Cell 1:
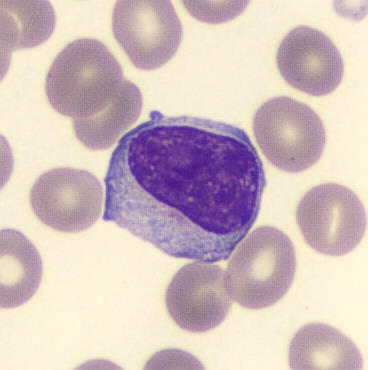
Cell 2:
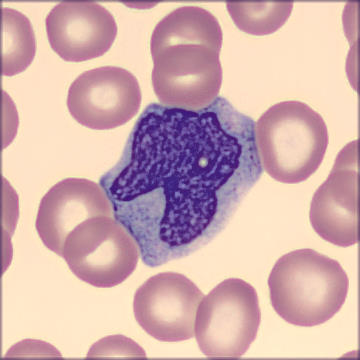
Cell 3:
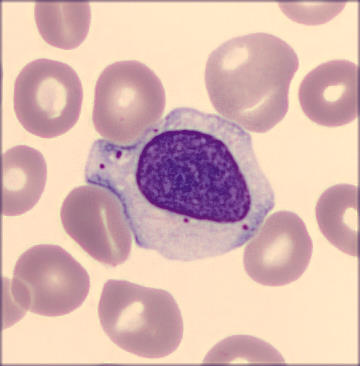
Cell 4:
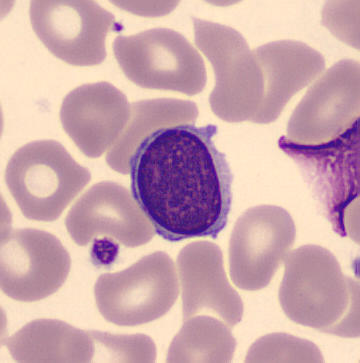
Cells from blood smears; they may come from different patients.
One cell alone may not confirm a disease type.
Cell 1: large granular lymphocyte
Cell 2: monocyte
Cell 3: large granular lymphocyte
Cell 4: chronic lymphocytic leukemia cell